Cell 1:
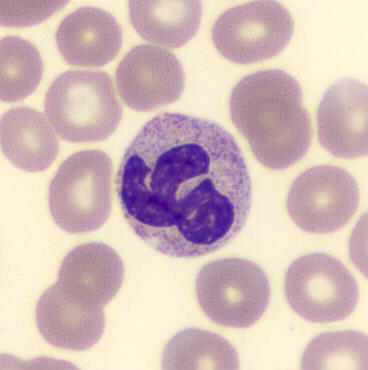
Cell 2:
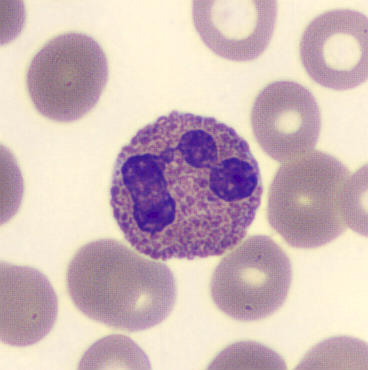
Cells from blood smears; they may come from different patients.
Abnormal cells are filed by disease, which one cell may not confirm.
Cell 1: neutrophil
Cell 2: eosinophil